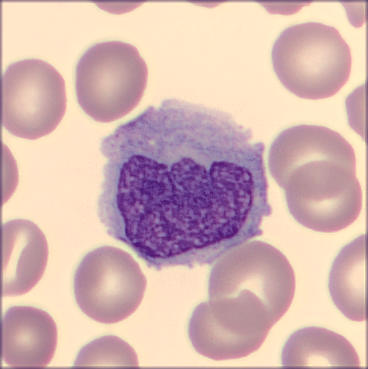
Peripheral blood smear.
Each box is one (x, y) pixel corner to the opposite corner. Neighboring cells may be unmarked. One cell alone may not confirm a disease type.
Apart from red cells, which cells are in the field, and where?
Monocyte: (97, 100) to (269, 271)